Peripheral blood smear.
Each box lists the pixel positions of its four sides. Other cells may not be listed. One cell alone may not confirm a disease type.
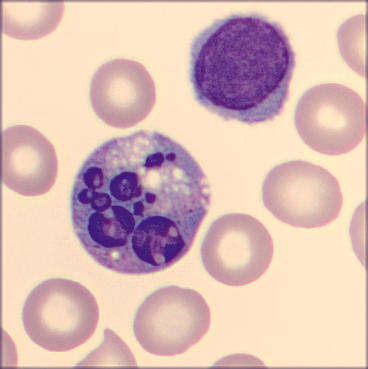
left=54, top=123, right=194, bottom=287: lysed cell
left=187, top=9, right=296, bottom=126: marginal zone lymphoma cell